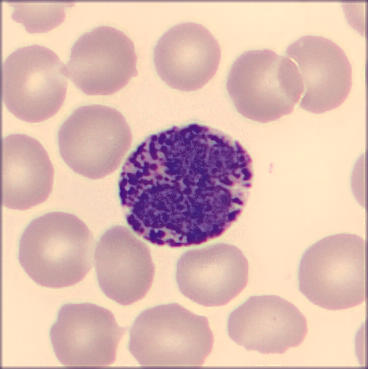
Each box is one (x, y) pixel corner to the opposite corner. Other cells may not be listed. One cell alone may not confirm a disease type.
Peripheral blood smear.
(117, 120) to (254, 249): basophil